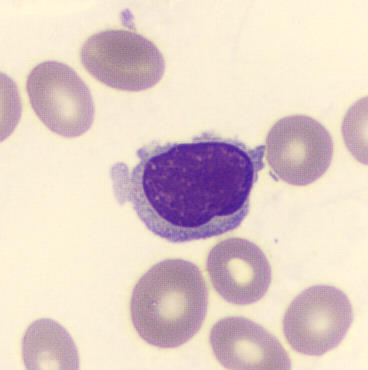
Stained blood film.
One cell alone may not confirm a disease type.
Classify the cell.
Lymphocyte.